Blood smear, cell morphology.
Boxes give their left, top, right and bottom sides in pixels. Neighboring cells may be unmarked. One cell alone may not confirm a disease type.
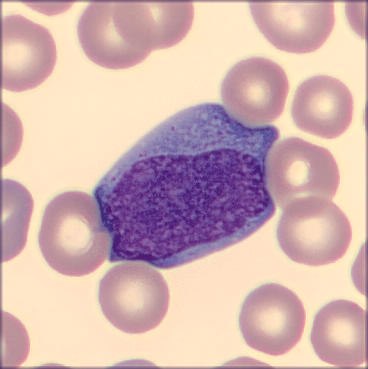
left=91, top=100, right=281, bottom=272: hyperbasophilic/activated lymphocyte